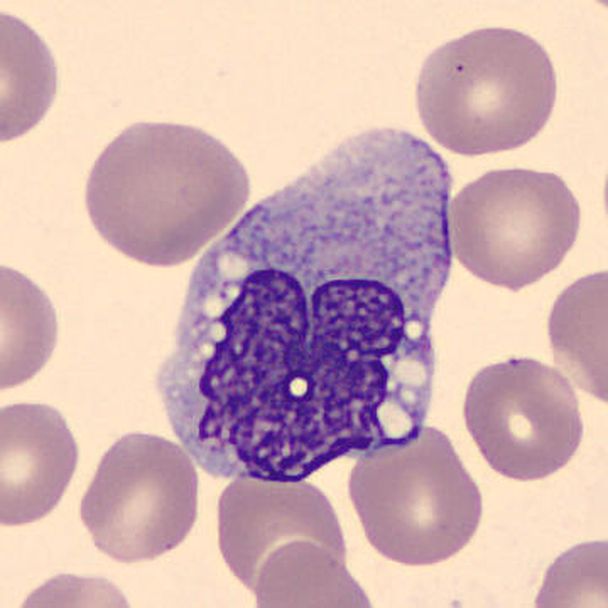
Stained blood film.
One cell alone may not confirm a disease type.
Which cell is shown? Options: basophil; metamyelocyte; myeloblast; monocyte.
Monocyte.